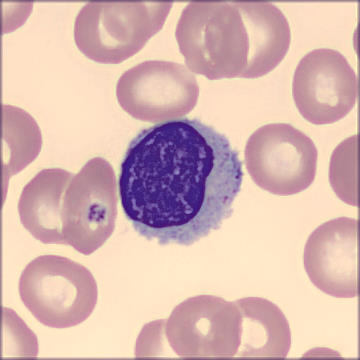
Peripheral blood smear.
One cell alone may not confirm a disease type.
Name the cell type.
This is a large granular lymphocyte.